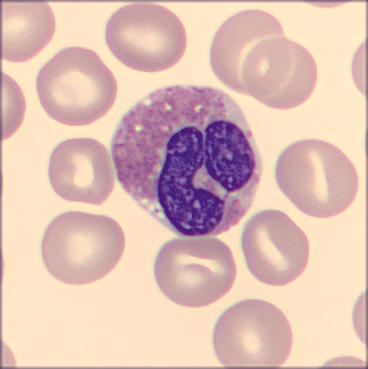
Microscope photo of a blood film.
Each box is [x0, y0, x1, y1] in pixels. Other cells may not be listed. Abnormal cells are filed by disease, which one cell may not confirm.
[108, 82, 262, 238]: eosinophil